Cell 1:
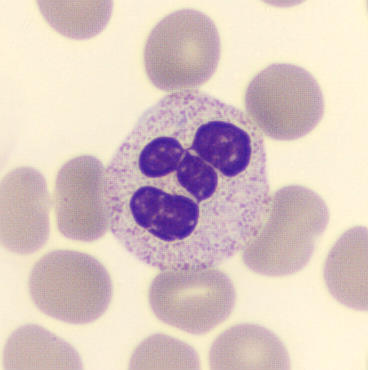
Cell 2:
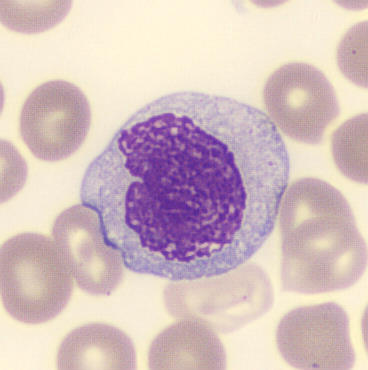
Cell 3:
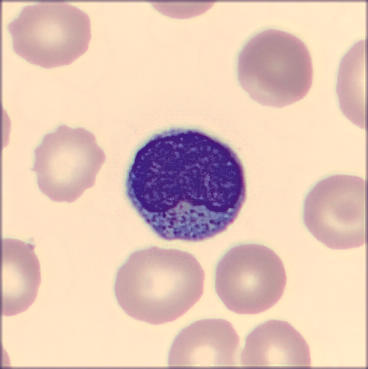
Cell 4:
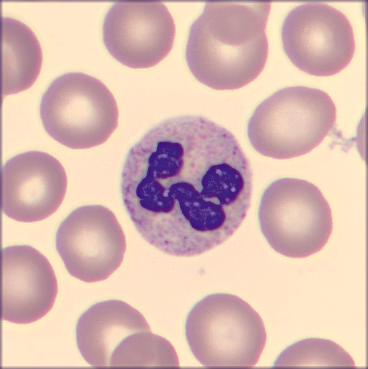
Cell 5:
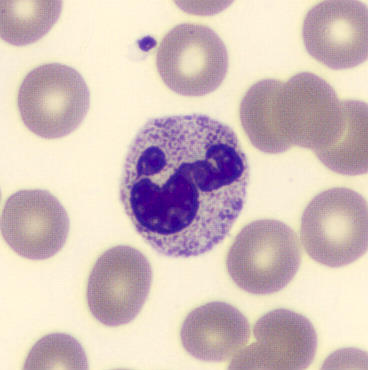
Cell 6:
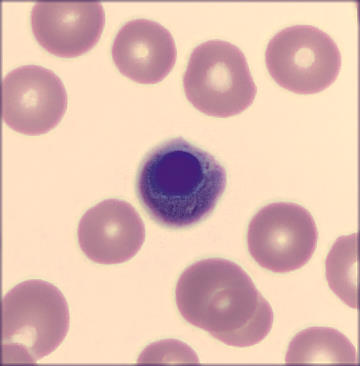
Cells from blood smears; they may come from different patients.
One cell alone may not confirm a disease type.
Cell 1: neutrophil
Cell 2: monocyte
Cell 3: large granular lymphocyte
Cell 4: neutrophil
Cell 5: neutrophil
Cell 6: erythroblast